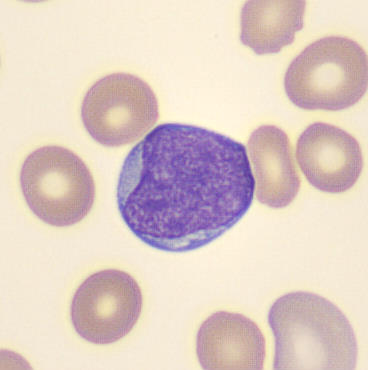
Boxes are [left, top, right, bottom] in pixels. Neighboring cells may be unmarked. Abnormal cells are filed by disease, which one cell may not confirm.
Blood smear, cell morphology.
Undifferentiated blast: [113, 119, 258, 256]